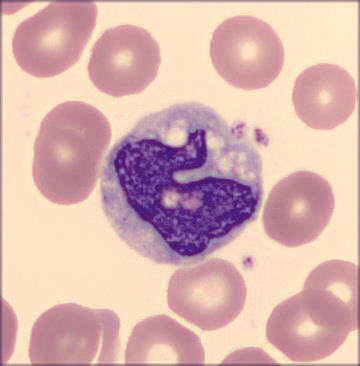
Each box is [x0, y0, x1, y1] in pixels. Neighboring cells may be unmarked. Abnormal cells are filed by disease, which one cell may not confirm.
Peripheral blood smear.
[98, 101, 263, 266]: monocyte